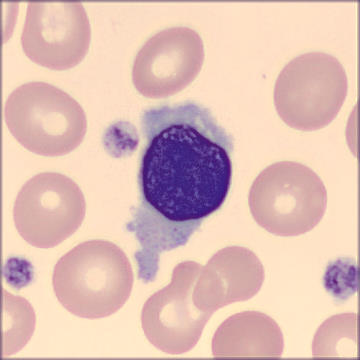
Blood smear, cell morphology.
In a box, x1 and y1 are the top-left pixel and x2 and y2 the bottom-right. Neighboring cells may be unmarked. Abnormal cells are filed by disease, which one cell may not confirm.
Large granular lymphocyte: x1=128 y1=101 x2=234 y2=278